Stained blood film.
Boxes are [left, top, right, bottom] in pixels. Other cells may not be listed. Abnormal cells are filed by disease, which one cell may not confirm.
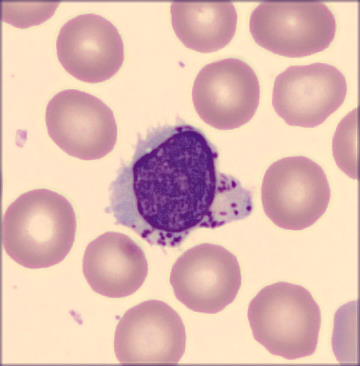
[110, 120, 221, 249]: large granular lymphocyte